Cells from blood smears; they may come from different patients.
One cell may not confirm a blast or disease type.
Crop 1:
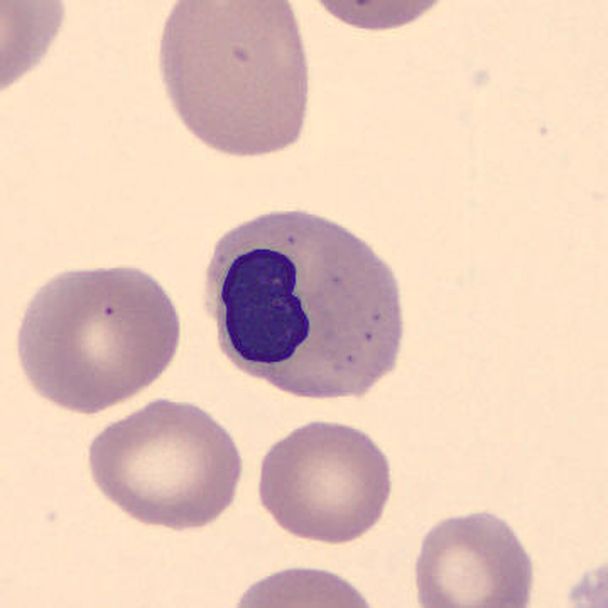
Erythroblast.
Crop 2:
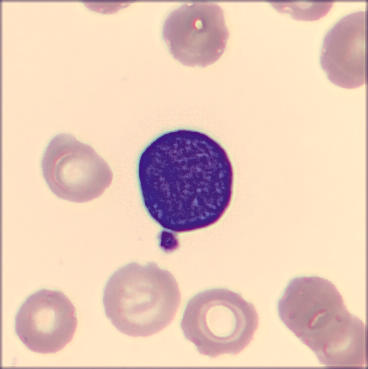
Lymphoblast.
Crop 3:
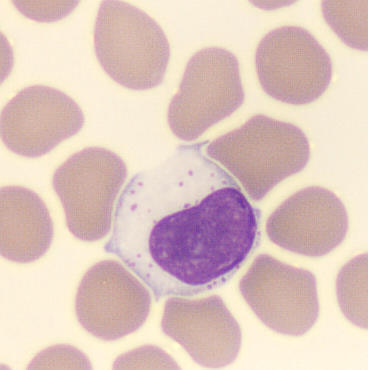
Large granular lymphocyte.
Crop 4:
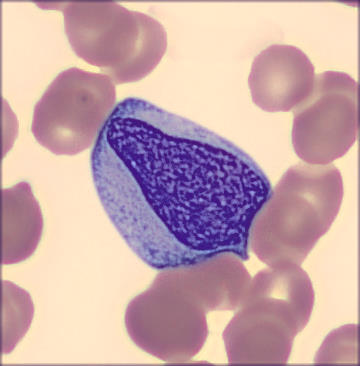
Myeloblast.